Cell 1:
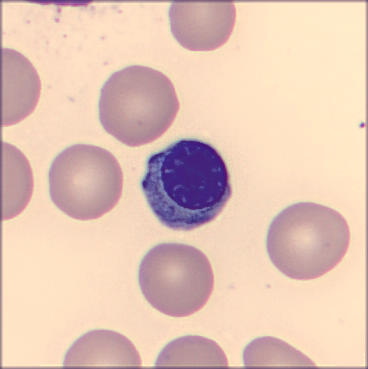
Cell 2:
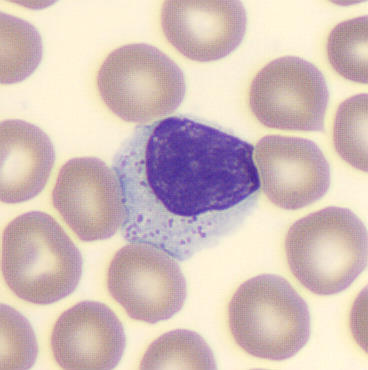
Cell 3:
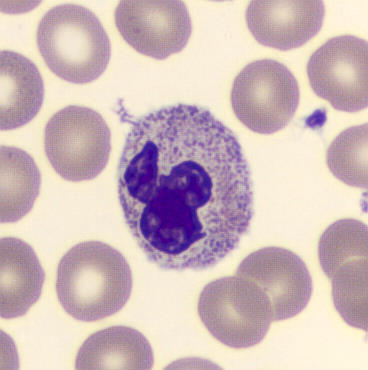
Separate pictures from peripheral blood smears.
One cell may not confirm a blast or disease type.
Cell 1: erythroblast
Cell 2: large granular lymphocyte
Cell 3: neutrophil